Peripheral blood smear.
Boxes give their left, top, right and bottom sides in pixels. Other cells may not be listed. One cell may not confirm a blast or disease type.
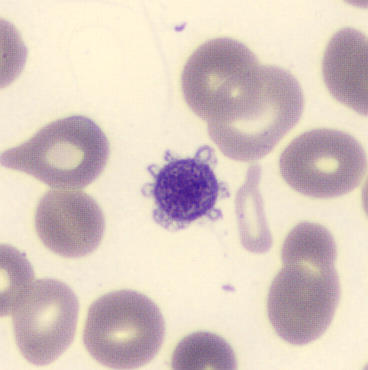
left=144, top=146, right=224, bottom=232: giant platelet